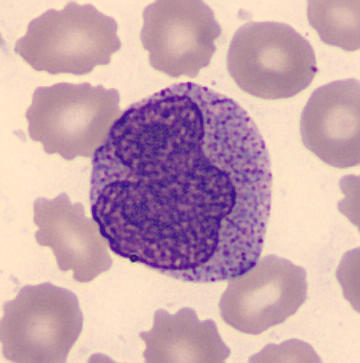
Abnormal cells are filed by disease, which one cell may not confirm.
Blood smear, cell morphology.
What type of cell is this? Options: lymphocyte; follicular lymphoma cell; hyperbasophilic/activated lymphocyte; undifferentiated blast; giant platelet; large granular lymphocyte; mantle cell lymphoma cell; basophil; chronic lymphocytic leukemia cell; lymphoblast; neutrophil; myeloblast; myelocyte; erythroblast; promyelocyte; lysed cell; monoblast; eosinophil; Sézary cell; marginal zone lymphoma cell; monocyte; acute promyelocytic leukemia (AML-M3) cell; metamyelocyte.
Promyelocyte.